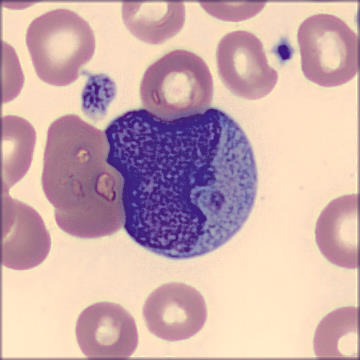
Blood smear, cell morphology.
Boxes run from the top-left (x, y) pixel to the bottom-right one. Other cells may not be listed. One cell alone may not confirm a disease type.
(102, 103) to (262, 260): myeloblast